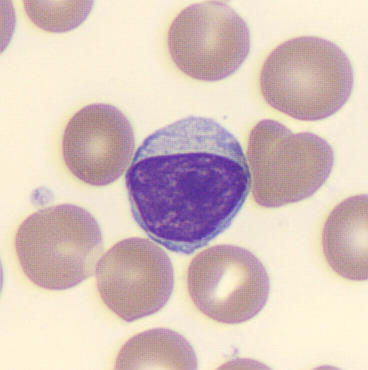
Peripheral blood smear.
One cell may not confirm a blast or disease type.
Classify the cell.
Chronic lymphocytic leukemia cell.